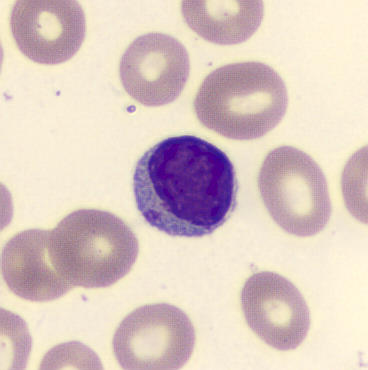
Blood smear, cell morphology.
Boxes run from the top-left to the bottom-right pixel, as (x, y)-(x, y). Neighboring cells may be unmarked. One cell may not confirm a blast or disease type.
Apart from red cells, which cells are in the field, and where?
Lymphocyte: (129, 133)-(240, 240)